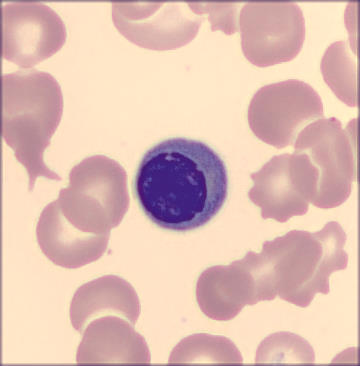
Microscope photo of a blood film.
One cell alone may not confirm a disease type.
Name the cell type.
This is an erythroblast.